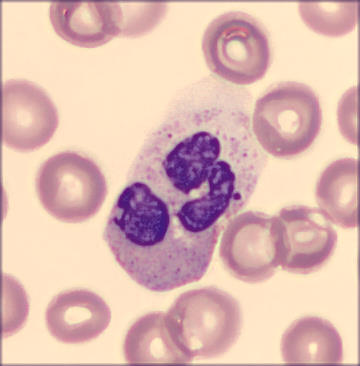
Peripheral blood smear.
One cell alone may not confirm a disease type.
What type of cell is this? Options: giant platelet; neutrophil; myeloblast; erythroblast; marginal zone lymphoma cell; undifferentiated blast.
Neutrophil.